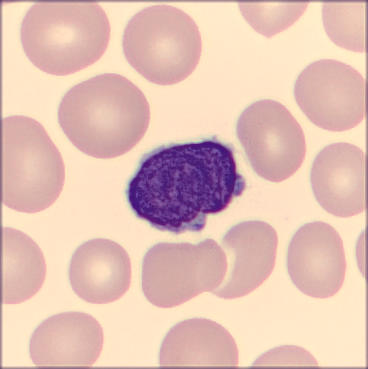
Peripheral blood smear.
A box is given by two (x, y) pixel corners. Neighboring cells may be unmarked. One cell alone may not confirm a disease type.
(124, 136)-(243, 234): Sézary cell